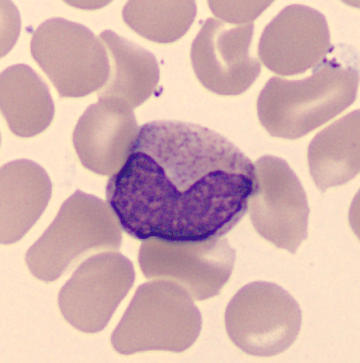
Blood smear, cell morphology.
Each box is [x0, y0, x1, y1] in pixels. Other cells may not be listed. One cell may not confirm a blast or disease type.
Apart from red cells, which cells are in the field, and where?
Metamyelocyte: [103, 118, 257, 248]